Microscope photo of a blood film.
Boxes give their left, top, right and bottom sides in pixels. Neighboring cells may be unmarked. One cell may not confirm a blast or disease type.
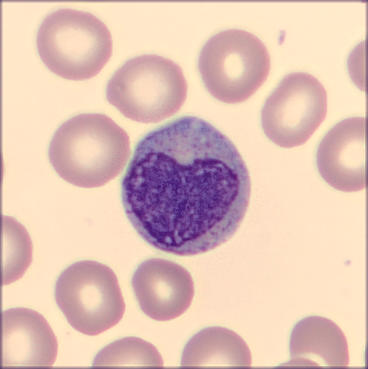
left=120, top=115, right=253, bottom=259: monocyte